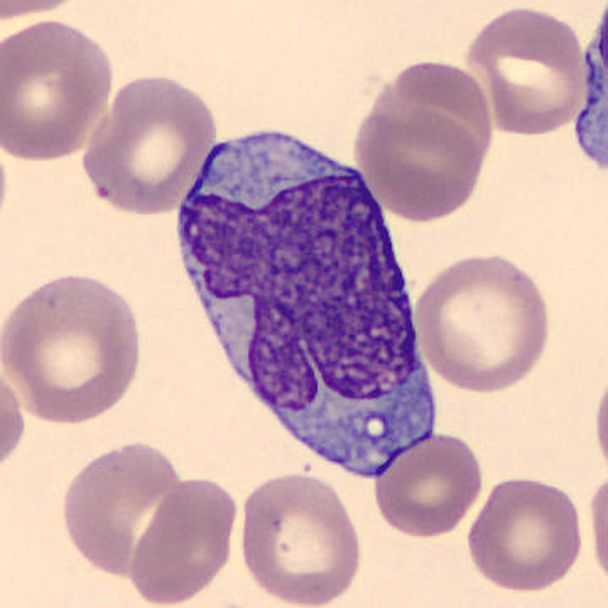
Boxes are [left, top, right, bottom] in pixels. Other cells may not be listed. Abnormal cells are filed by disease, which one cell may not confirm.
Stained blood film.
[172, 128, 439, 477]: monoblast